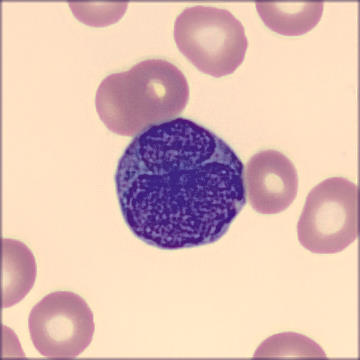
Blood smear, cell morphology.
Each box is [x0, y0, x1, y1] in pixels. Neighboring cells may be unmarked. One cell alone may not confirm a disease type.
[112, 116, 248, 252]: acute promyelocytic leukemia (AML-M3) cell